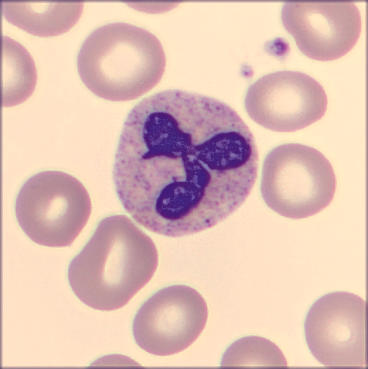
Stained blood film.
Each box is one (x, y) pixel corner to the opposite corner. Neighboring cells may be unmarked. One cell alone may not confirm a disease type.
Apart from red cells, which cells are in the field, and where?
Neutrophil: (111, 86) to (258, 239)